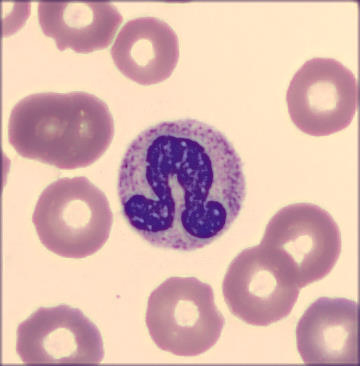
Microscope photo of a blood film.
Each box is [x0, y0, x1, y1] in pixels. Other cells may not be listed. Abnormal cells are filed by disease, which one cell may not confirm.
Neutrophil: [116, 116, 247, 253]